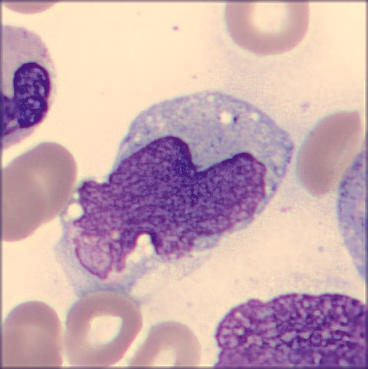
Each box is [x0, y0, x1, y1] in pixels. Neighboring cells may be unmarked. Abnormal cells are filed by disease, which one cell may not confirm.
Blood smear, cell morphology.
Monoblast: [59, 87, 298, 300]
Lysed cell: [209, 287, 362, 369]